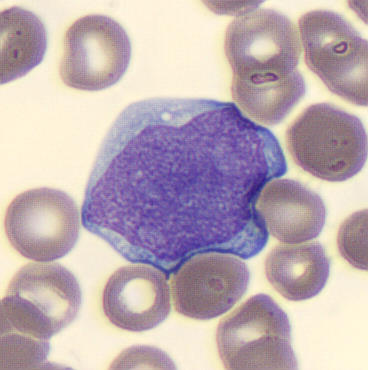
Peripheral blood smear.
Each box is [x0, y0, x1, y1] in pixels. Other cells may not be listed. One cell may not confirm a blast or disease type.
[73, 87, 289, 276]: monoblast